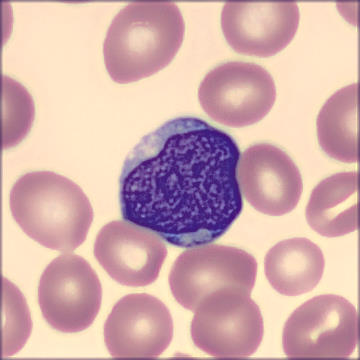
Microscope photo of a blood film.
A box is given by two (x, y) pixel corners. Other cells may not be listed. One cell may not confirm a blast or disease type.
(117, 114)-(247, 249): undifferentiated blast